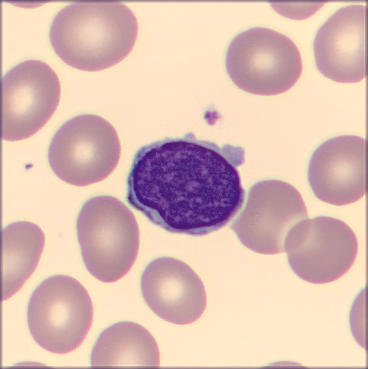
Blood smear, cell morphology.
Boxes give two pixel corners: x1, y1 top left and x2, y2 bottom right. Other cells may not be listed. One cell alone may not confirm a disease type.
x1=125 y1=134 x2=244 y2=237: lymphocyte